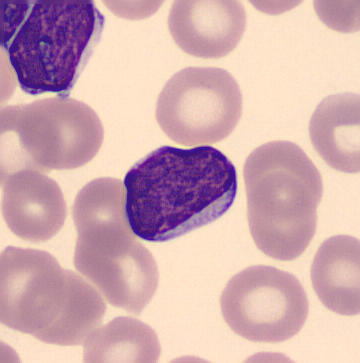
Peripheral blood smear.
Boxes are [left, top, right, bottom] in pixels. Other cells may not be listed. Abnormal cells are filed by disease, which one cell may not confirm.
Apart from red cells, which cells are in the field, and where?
Chronic lymphocytic leukemia cell: [10, 0, 81, 90]
Chronic lymphocytic leukemia cell: [123, 142, 239, 243]